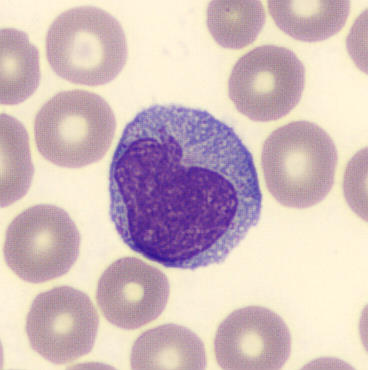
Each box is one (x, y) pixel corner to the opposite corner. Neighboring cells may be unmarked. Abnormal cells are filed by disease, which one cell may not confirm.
Peripheral blood smear.
Hyperbasophilic/activated lymphocyte: (105, 101) to (263, 272)